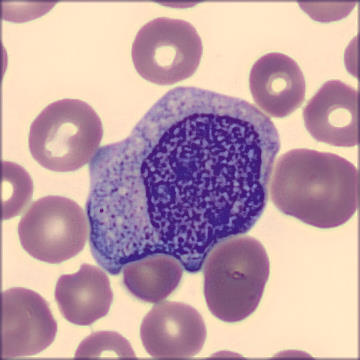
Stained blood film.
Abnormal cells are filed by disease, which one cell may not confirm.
Classified as an acute promyelocytic leukemia (AML-M3) cell.